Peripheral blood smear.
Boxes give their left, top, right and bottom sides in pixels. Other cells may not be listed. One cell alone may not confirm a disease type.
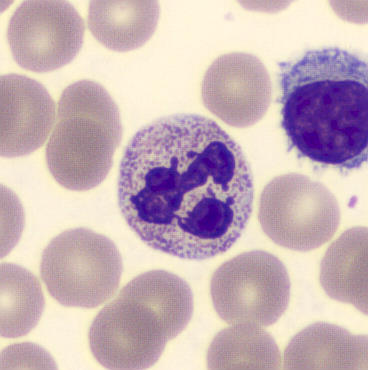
left=115, top=111, right=257, bottom=263: neutrophil
left=275, top=44, right=368, bottom=173: lymphocyte